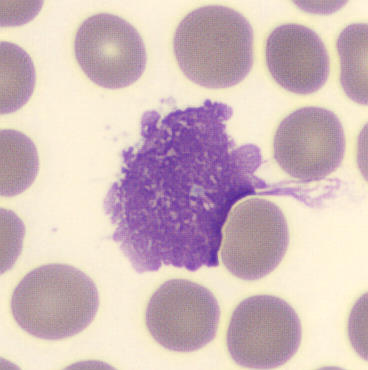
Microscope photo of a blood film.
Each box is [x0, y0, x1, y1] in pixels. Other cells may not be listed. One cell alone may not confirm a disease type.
[101, 99, 261, 274]: lysed cell